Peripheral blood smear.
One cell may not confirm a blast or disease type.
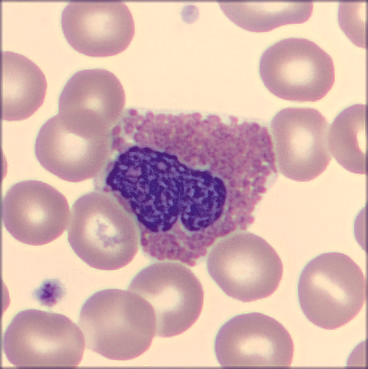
This is an eosinophil.